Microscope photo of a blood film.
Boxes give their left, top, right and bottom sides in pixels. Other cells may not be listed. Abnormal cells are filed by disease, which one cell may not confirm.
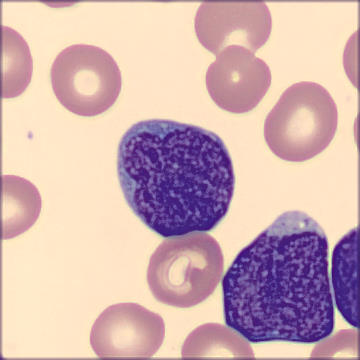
Undifferentiated blast: left=114, top=116, right=238, bottom=236
Undifferentiated blast: left=221, top=208, right=334, bottom=345